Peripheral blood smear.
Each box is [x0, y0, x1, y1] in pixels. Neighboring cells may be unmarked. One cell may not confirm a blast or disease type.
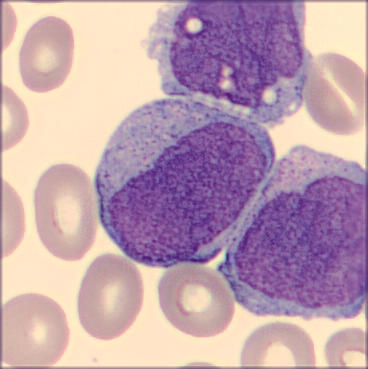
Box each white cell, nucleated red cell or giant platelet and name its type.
3 cells are marked: monoblast (3).
Monoblast: [91, 95, 273, 268]
Monoblast: [139, 0, 313, 113]
Monoblast: [224, 143, 357, 310]